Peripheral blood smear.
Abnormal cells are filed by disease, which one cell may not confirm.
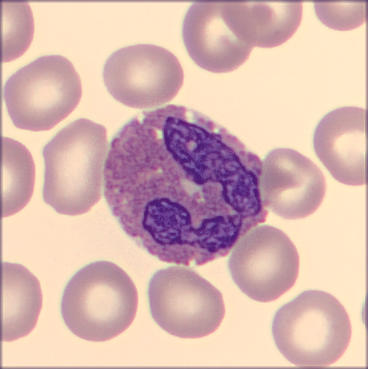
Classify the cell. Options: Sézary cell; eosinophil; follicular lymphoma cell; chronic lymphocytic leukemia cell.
Eosinophil.